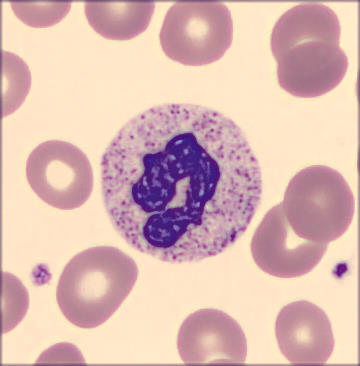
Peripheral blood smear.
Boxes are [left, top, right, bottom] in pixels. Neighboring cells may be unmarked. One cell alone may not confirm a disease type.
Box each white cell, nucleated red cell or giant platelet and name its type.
Neutrophil: [99, 100, 262, 266]